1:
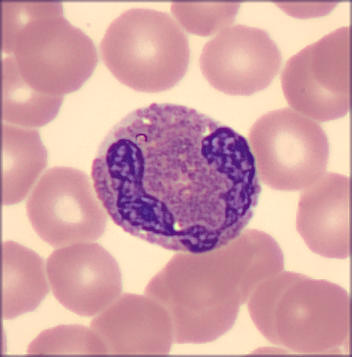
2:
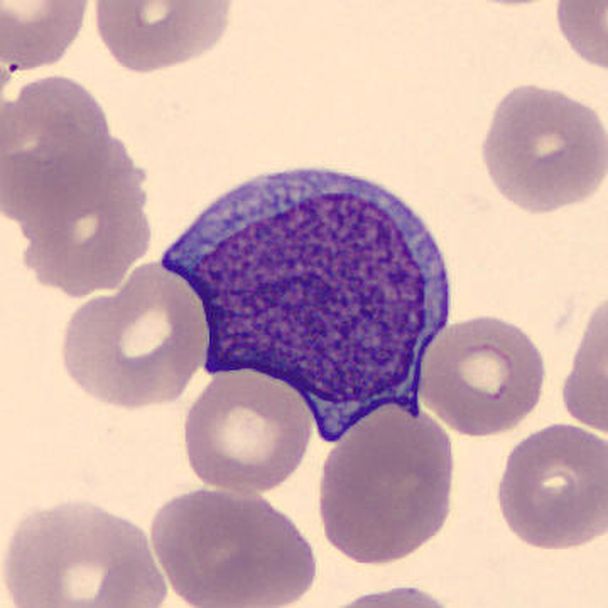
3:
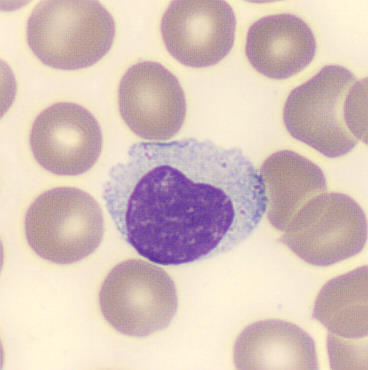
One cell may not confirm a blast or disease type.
Separate pictures from peripheral blood smears.
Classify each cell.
1: eosinophil
2: myeloblast
3: large granular lymphocyte